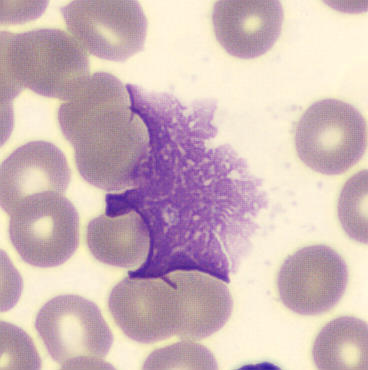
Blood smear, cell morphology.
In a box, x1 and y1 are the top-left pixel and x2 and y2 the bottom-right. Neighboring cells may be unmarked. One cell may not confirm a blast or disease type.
Lysed cell: x1=101 y1=91 x2=264 y2=285